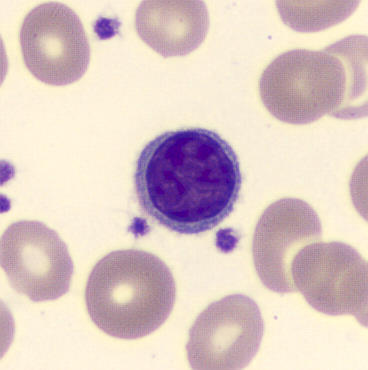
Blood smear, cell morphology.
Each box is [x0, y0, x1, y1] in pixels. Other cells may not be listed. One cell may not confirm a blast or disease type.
Lymphocyte: [133, 122, 244, 235]